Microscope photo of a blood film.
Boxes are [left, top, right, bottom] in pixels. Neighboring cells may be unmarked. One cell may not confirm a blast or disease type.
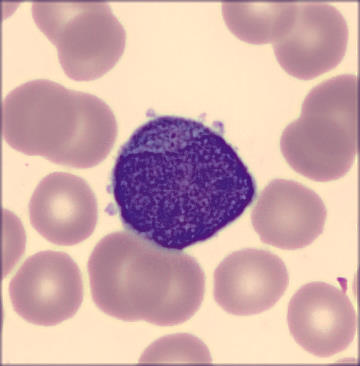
Acute promyelocytic leukemia (AML-M3) cell: [108, 114, 257, 252]